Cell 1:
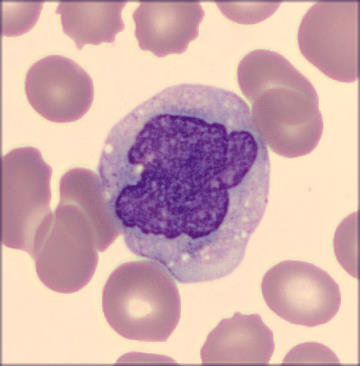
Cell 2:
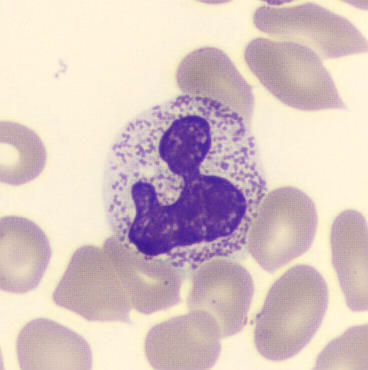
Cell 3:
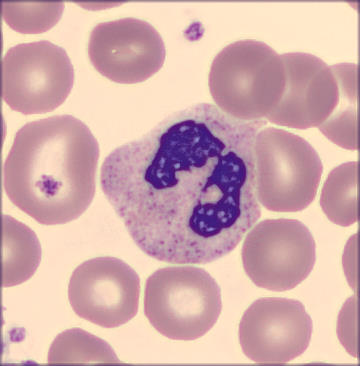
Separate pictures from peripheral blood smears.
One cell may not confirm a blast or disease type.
Cell 1: monocyte
Cell 2: neutrophil
Cell 3: neutrophil